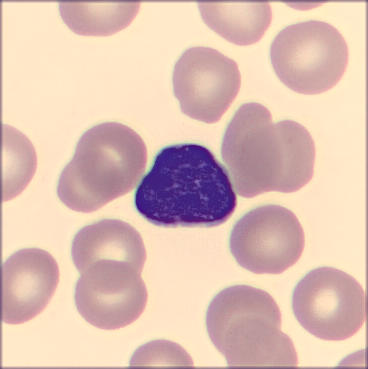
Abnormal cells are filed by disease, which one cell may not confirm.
Blood smear, cell morphology.
Cell type: chronic lymphocytic leukemia cell.